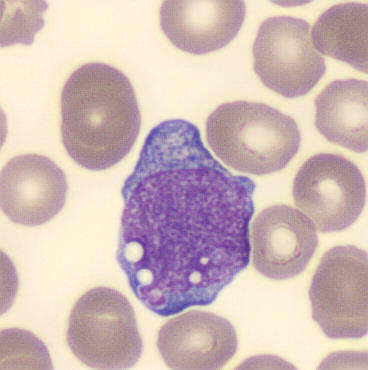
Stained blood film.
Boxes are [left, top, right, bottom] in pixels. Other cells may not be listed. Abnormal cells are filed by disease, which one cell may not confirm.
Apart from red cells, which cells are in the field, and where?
Undifferentiated blast: [112, 114, 260, 321]